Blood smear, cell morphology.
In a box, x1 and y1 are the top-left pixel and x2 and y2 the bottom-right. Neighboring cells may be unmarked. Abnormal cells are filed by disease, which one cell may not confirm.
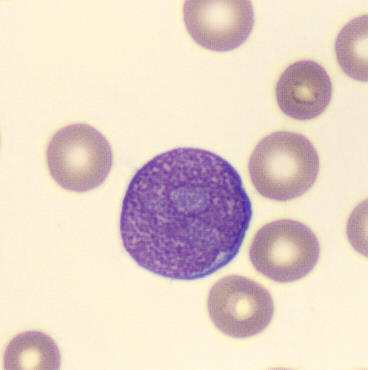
Undifferentiated blast: x1=118 y1=142 x2=254 y2=284